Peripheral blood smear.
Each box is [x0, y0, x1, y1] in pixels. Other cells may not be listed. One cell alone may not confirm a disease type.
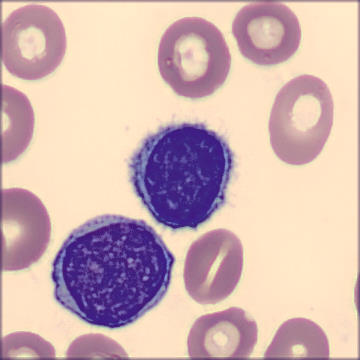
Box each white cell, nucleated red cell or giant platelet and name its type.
Lymphocyte: [50, 211, 174, 330]
Lymphocyte: [128, 119, 236, 231]